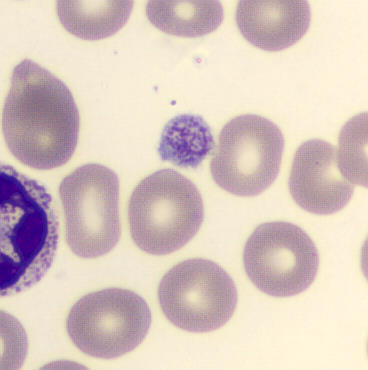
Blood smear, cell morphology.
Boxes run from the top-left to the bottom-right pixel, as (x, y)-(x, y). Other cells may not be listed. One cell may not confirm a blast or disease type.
Giant platelet: (144, 95)-(205, 234)